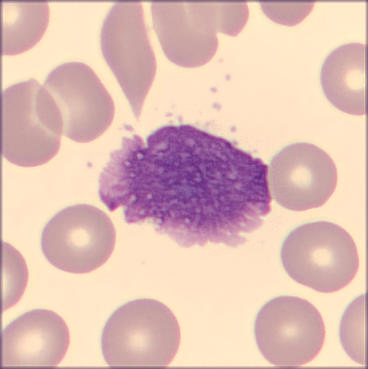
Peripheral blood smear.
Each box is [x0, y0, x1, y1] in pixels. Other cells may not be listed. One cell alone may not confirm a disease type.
Lysed cell: [98, 122, 272, 249]